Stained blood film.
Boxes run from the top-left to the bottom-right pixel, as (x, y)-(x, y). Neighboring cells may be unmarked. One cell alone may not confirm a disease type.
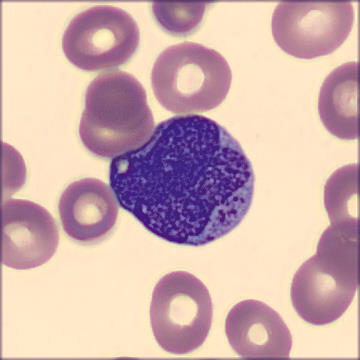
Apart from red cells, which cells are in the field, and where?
Acute promyelocytic leukemia (AML-M3) cell: (108, 113)-(257, 249)